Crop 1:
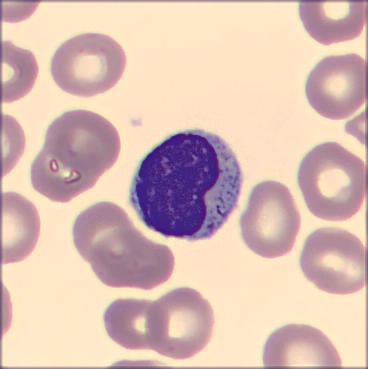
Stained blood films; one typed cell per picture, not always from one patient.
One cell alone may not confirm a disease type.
Large granular lymphocyte.
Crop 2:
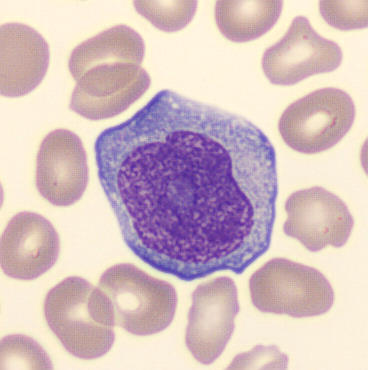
Monoblast.